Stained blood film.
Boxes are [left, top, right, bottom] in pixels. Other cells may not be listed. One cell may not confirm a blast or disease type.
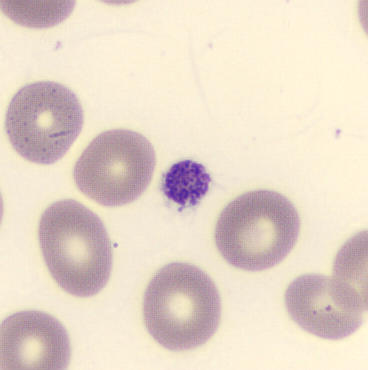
Giant platelet: [149, 147, 224, 214]